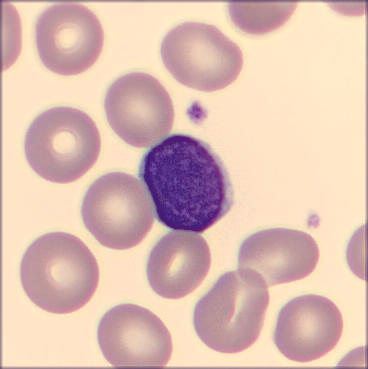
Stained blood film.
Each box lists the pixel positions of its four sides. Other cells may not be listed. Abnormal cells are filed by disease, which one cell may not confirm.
Follicular lymphoma cell: left=138, top=133, right=231, bottom=232